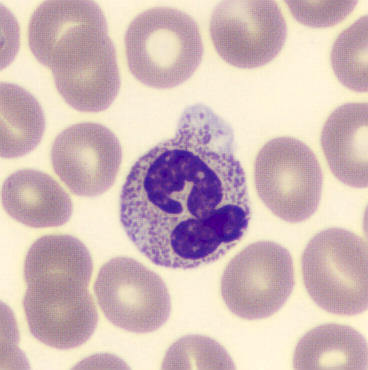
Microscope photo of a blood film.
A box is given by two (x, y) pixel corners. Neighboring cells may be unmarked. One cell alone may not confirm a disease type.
(116, 106)-(255, 272): neutrophil